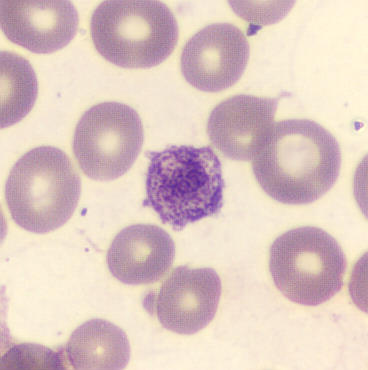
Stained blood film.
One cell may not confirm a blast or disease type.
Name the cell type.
The cell is a giant platelet.